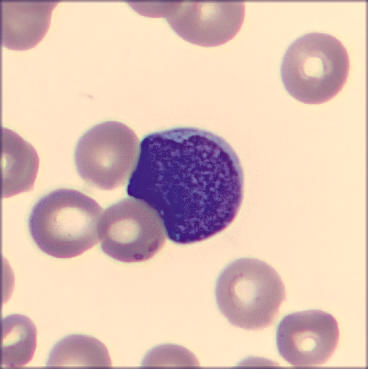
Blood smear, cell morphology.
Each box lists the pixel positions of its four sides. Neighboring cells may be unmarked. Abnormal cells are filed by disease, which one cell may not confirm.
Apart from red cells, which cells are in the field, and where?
Undifferentiated blast: left=127, top=124, right=244, bottom=244